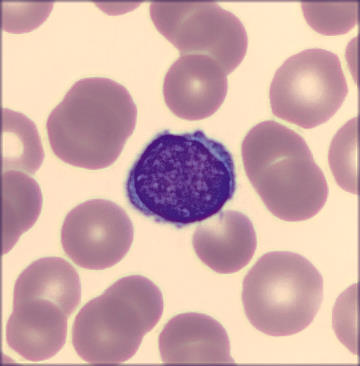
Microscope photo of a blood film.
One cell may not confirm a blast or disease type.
This is a lymphocyte.